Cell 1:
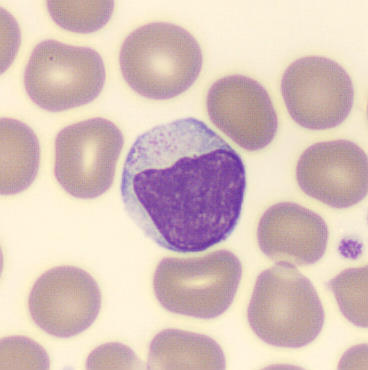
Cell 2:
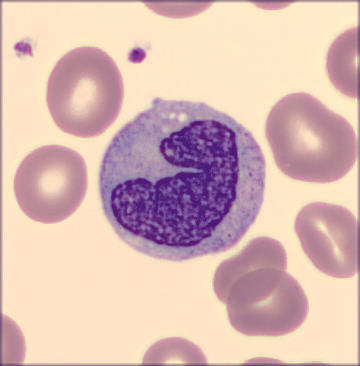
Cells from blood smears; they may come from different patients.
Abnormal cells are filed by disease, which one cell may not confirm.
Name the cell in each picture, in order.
Cell 1: large granular lymphocyte
Cell 2: monocyte